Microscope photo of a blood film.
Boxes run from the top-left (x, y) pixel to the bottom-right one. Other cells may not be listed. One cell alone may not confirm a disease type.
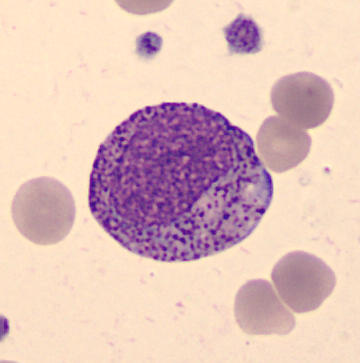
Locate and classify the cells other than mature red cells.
Promyelocyte: (85, 97) to (269, 265)